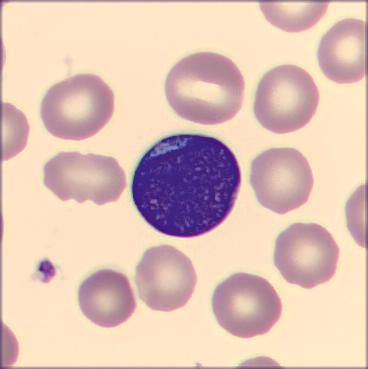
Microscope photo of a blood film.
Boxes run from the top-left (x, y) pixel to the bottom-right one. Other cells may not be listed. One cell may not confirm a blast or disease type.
Lymphoblast: (128, 129) to (242, 239)